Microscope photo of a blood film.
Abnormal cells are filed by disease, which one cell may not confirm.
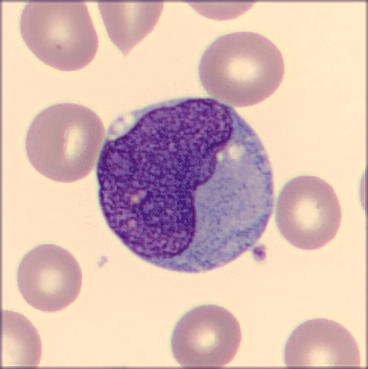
Monoblast.